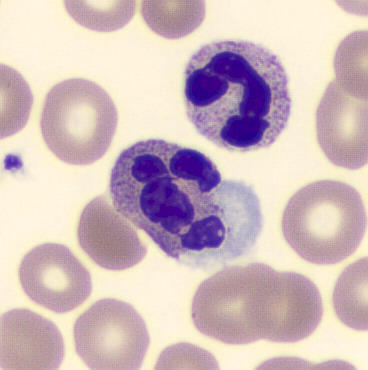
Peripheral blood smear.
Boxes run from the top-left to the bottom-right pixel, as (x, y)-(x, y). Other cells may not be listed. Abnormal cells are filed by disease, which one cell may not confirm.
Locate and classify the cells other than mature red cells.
Neutrophil: (108, 135)-(261, 271)
Neutrophil: (182, 36)-(293, 152)